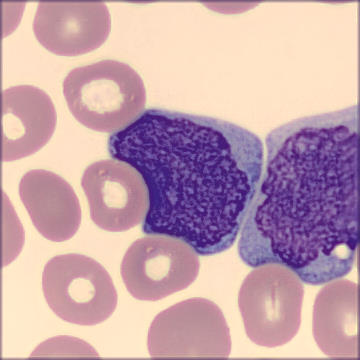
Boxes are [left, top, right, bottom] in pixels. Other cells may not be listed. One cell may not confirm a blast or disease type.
Microscope photo of a blood film.
[108, 106, 262, 257]: undifferentiated blast
[238, 104, 359, 288]: undifferentiated blast